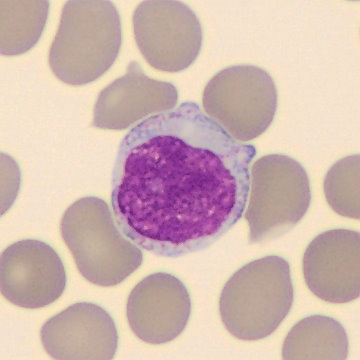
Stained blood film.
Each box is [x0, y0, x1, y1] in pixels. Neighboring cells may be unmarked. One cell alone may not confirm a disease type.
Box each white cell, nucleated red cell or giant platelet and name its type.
Chronic lymphocytic leukemia cell: [108, 102, 256, 261]